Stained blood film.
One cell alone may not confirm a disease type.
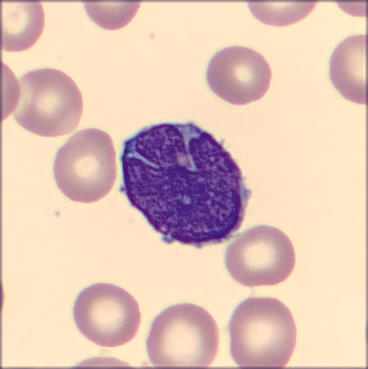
This is a lymphoblast.